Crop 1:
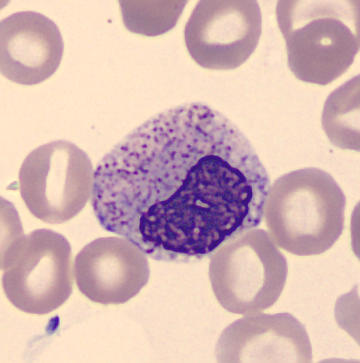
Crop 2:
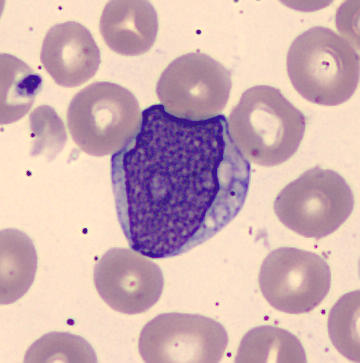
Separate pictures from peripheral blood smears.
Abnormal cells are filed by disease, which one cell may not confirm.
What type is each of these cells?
Crop 1: metamyelocyte
Crop 2: myeloblast